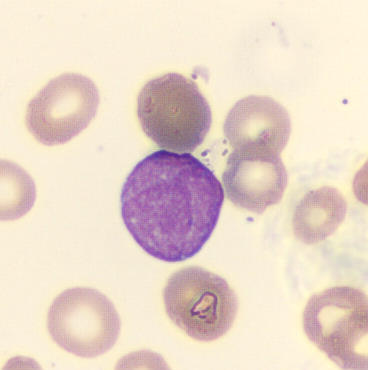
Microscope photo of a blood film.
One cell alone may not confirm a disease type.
Lymphoblast.